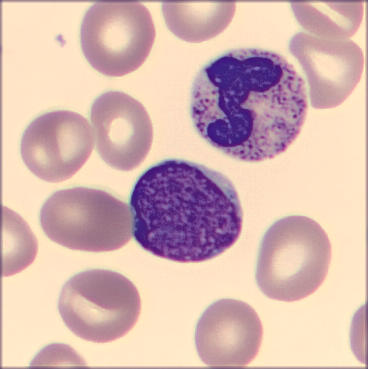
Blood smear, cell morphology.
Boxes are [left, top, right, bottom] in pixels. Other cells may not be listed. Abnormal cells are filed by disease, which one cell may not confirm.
[128, 156, 244, 262]: lymphoblast
[188, 44, 308, 163]: neutrophil